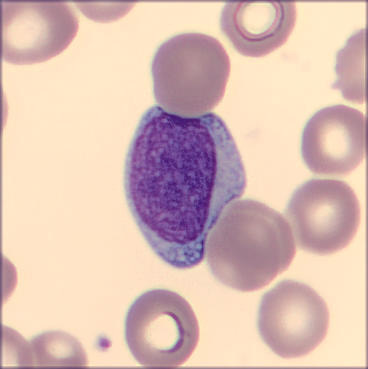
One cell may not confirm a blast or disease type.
Blood smear, cell morphology.
The cell is a lymphocyte.